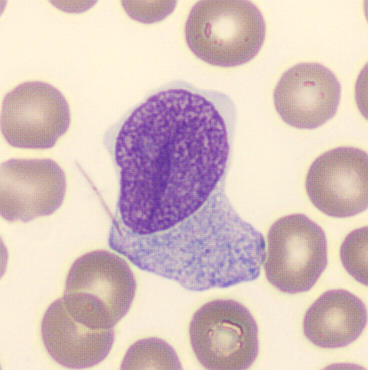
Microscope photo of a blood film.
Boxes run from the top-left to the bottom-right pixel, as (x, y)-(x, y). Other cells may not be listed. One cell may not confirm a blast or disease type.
(97, 81)-(264, 296): monoblast